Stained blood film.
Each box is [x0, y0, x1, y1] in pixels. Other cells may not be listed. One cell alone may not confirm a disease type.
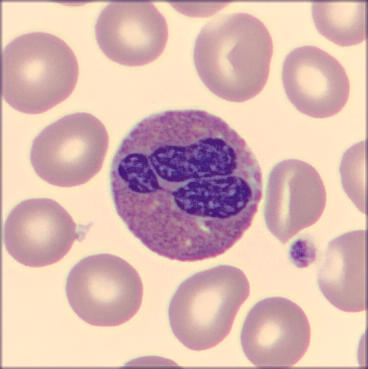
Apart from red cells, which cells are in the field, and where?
Eosinophil: [107, 107, 264, 263]